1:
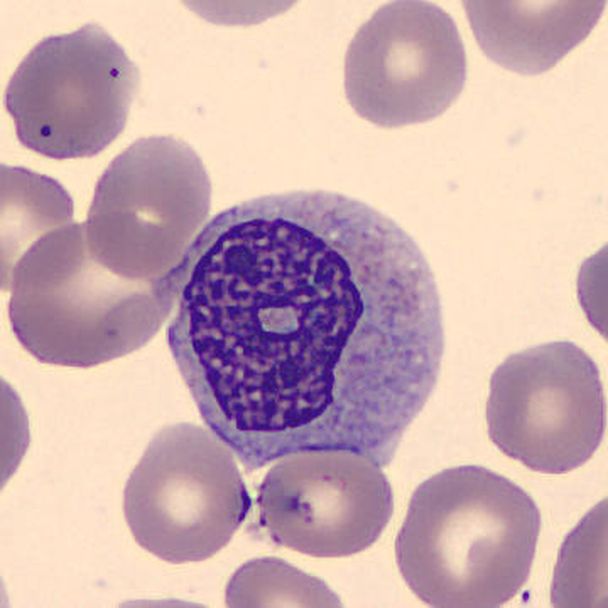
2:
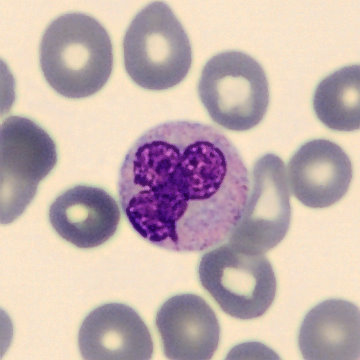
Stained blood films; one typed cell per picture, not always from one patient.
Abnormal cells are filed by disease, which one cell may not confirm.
1: monocyte
2: neutrophil